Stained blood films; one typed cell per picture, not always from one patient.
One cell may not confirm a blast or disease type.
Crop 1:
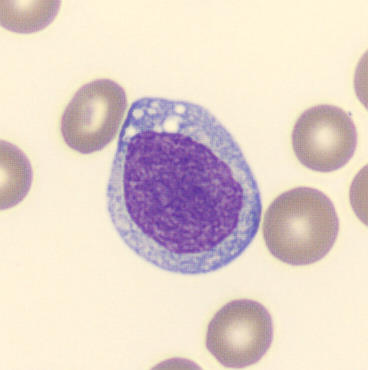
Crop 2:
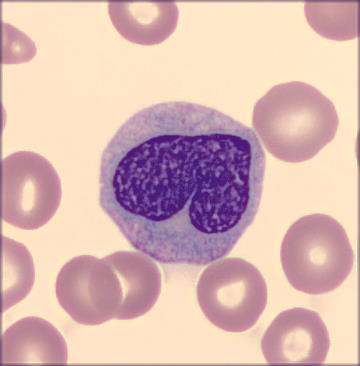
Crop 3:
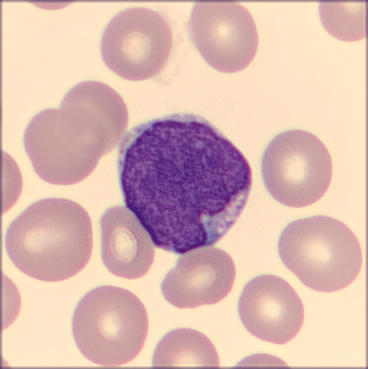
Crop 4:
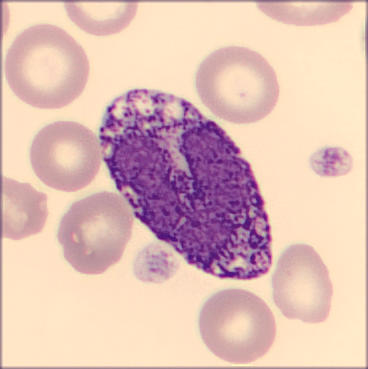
Crop 1: monoblast
Crop 2: monocyte
Crop 3: lymphoblast
Crop 4: basophil